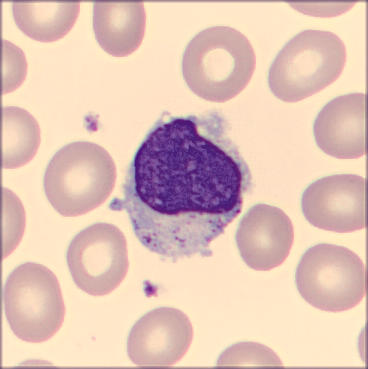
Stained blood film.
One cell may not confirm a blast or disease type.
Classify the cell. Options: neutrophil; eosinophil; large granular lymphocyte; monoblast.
Large granular lymphocyte.